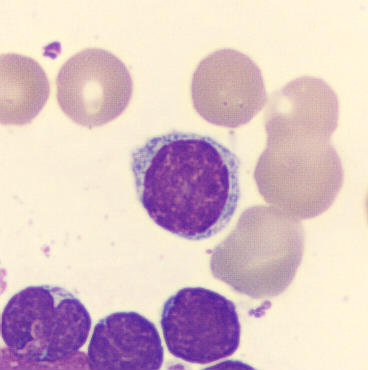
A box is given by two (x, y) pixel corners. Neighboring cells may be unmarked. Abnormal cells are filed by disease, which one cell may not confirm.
Peripheral blood smear.
Follicular lymphoma cell: (3, 279)-(83, 363)
Follicular lymphoma cell: (91, 289)-(135, 370)
Follicular lymphoma cell: (129, 128)-(242, 240)
Follicular lymphoma cell: (146, 277)-(257, 357)
4 cells are marked: follicular lymphoma cell (4).